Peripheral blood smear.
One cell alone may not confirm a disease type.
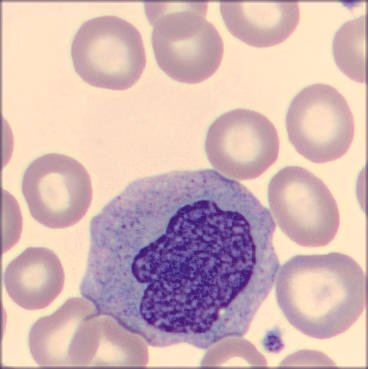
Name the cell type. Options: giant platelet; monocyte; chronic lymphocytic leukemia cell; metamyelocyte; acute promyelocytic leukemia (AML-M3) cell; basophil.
Monocyte.